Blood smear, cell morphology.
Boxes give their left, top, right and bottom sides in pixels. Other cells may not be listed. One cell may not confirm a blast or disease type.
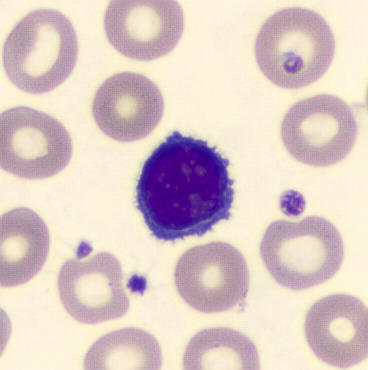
Lymphocyte: left=133, top=129, right=237, bottom=242